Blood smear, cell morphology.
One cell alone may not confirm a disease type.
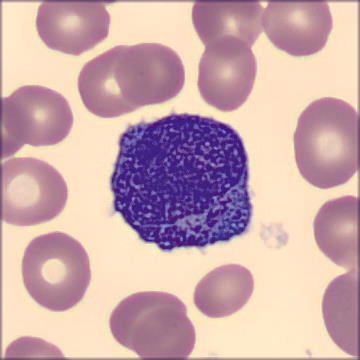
Cell type: acute promyelocytic leukemia (AML-M3) cell.